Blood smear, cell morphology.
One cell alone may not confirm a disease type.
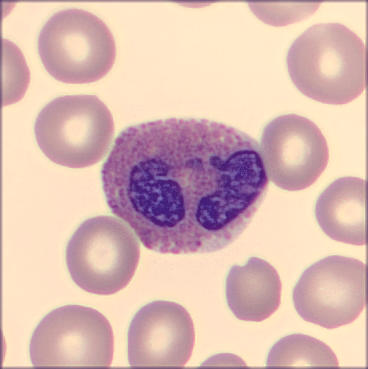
Cell type: eosinophil.